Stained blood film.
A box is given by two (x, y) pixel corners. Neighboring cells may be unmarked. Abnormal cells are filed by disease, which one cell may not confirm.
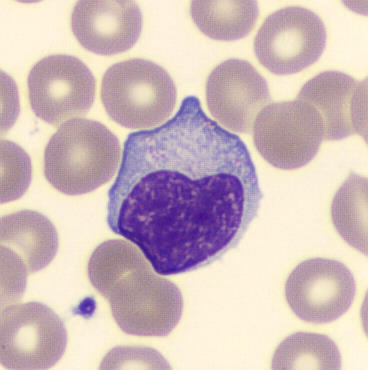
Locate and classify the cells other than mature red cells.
Hyperbasophilic/activated lymphocyte: (105, 98)-(264, 277)